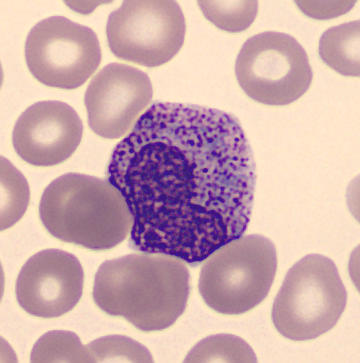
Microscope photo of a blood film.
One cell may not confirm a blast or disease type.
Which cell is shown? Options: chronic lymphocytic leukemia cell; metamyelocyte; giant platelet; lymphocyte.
This is a metamyelocyte.